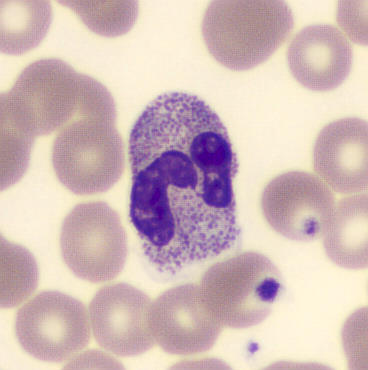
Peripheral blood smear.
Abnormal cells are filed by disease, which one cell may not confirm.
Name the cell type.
Neutrophil.